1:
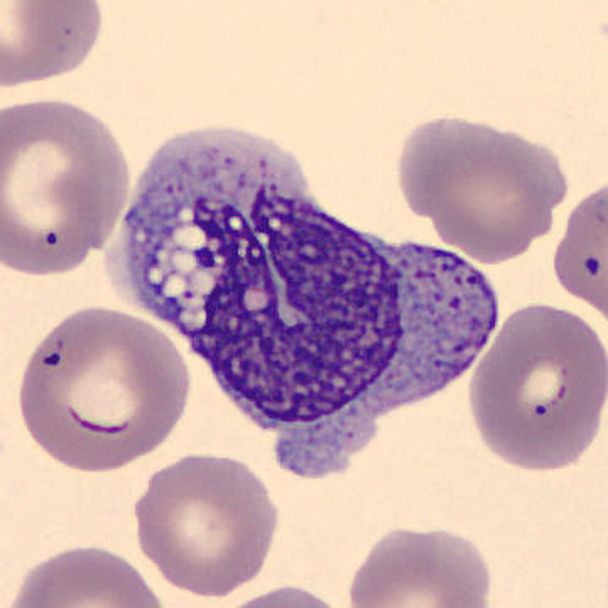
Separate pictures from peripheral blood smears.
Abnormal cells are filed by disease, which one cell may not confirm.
Monocyte.
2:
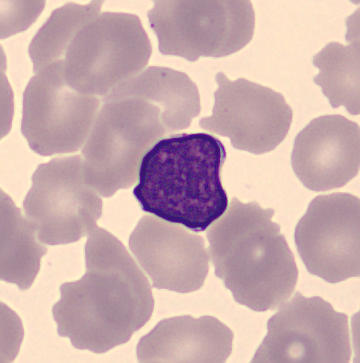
Follicular lymphoma cell.
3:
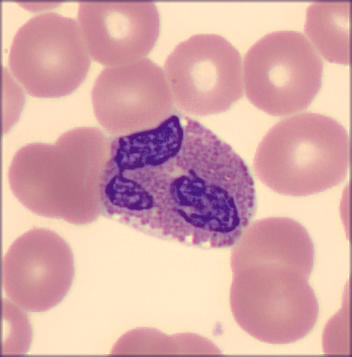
Eosinophil.
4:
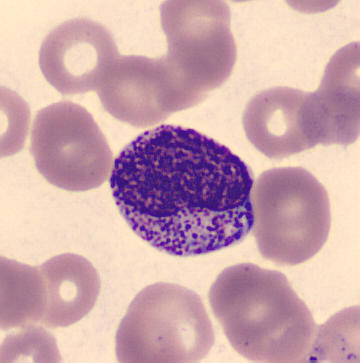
Myelocyte.
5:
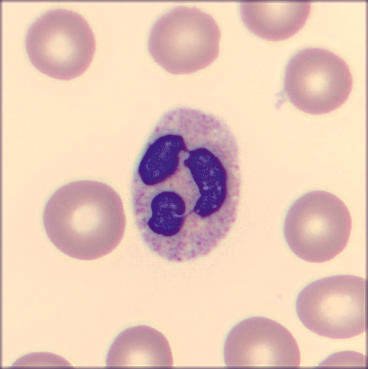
Neutrophil.
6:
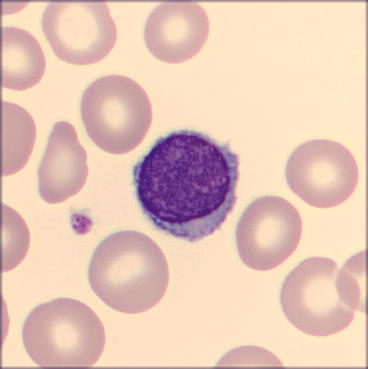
Marginal zone lymphoma cell.